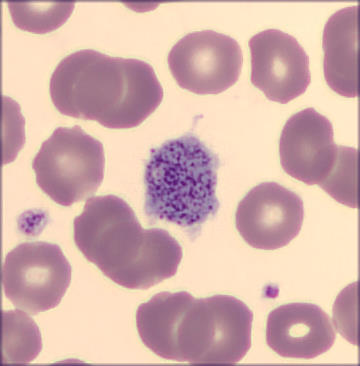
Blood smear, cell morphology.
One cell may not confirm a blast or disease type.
Giant platelet.